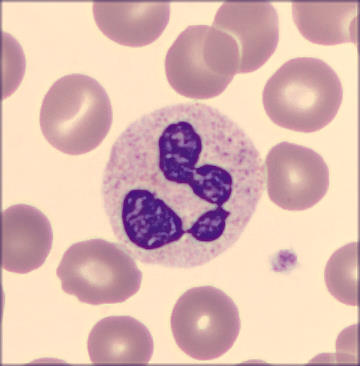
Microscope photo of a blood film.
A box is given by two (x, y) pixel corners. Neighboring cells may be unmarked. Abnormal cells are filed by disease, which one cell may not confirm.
Neutrophil: (100, 101)-(264, 270)